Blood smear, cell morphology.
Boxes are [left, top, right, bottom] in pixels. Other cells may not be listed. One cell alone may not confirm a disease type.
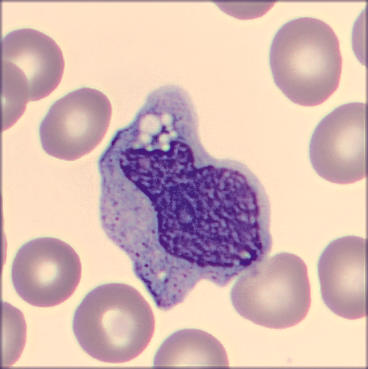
[94, 84, 268, 312]: monocyte